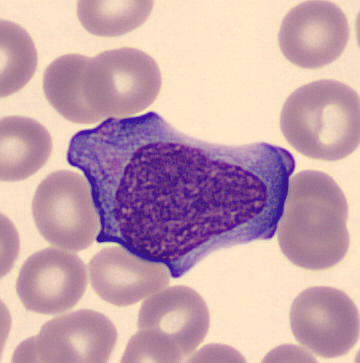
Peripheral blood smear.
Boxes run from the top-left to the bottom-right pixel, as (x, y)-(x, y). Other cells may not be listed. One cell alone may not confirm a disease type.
(68, 110)-(294, 279): hyperbasophilic/activated lymphocyte